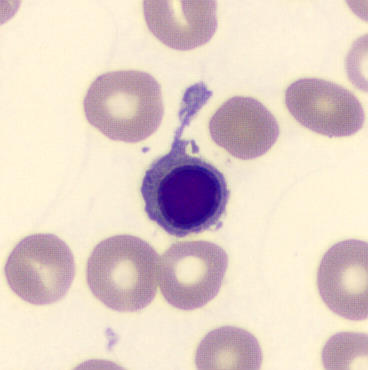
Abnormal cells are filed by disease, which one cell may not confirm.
Stained blood film.
Cell type: erythroblast.